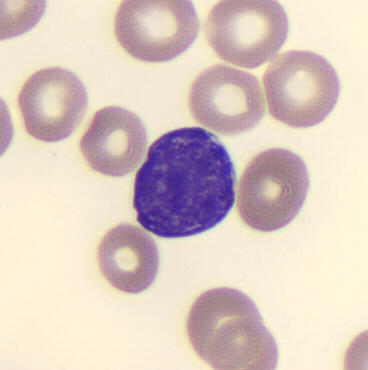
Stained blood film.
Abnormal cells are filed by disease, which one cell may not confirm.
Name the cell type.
Lymphoblast.